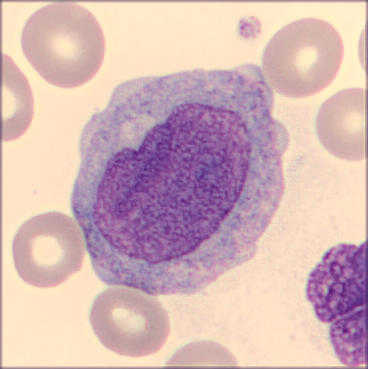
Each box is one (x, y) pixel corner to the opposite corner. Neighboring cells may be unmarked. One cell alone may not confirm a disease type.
Peripheral blood smear.
Monoblast: (72, 63) to (286, 296)
Lysed cell: (305, 238) to (366, 365)